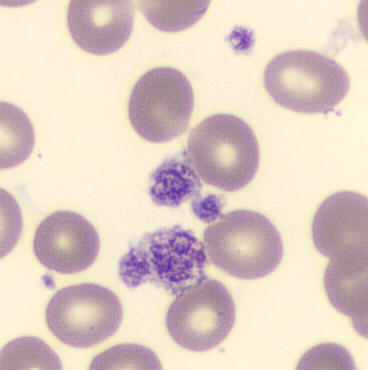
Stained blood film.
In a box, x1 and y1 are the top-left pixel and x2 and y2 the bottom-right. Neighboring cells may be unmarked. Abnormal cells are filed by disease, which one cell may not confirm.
Giant platelet: x1=116 y1=224 x2=211 y2=297